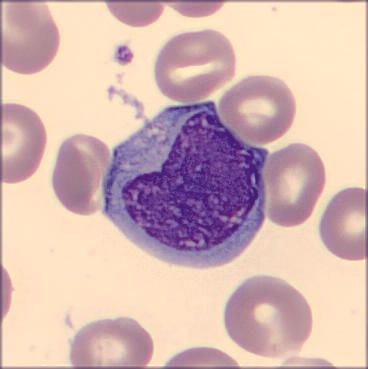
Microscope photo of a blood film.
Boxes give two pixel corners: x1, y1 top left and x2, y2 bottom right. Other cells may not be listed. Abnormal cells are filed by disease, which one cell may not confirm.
Hyperbasophilic/activated lymphocyte: x1=100 y1=102 x2=270 y2=270